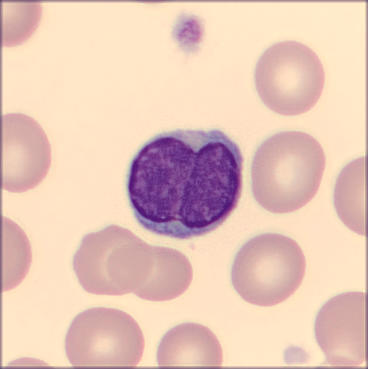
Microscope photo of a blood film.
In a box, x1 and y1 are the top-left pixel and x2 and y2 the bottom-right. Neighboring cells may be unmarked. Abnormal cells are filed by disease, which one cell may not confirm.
Lymphocyte: x1=126 y1=125 x2=243 y2=239